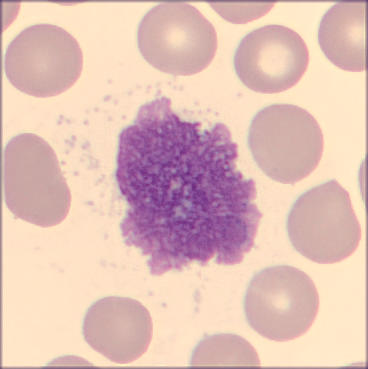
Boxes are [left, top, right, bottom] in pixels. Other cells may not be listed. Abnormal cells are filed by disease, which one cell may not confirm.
Microscope photo of a blood film.
Lysed cell: [112, 99, 260, 274]